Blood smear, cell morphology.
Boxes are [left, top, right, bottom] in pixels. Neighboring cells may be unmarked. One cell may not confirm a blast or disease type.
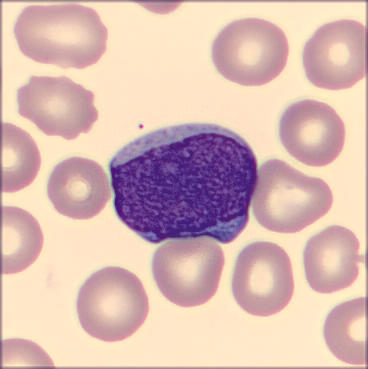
[106, 118, 258, 249]: lymphoblast